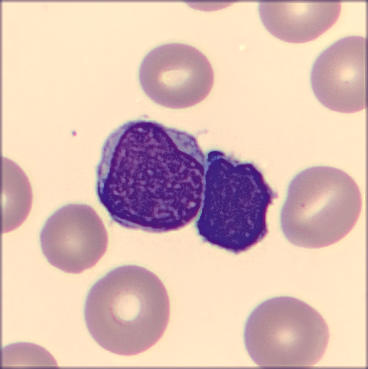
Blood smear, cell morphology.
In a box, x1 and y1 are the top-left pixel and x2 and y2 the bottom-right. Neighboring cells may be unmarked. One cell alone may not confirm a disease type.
Lymphoblast: x1=95 y1=117 x2=204 y2=234
Lymphoblast: x1=196 y1=144 x2=273 y2=253